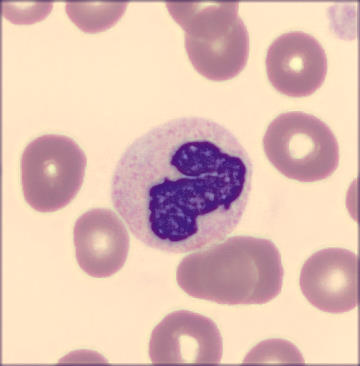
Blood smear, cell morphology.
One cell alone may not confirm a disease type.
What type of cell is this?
This is a neutrophil.